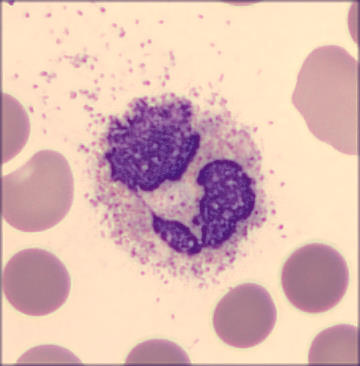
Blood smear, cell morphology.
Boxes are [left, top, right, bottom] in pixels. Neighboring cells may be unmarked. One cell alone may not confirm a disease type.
Lysed cell: [88, 93, 264, 290]